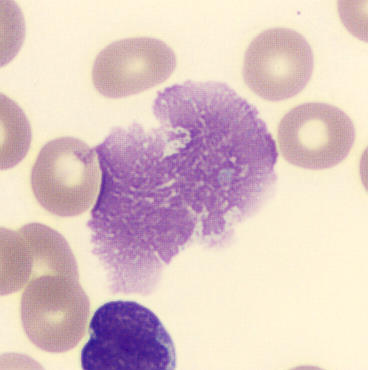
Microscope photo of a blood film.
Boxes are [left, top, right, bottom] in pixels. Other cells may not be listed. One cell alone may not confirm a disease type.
[85, 85, 275, 298]: lysed cell